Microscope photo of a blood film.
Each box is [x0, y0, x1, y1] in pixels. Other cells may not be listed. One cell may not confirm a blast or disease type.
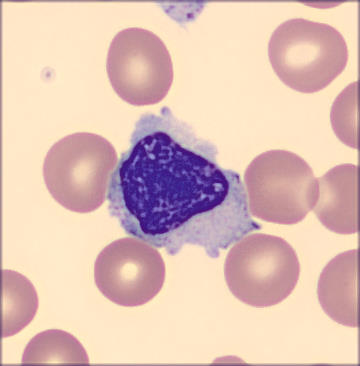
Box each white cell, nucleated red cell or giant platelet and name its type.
Marginal zone lymphoma cell: [103, 109, 250, 258]
Marginal zone lymphoma cell: [149, 1, 211, 24]